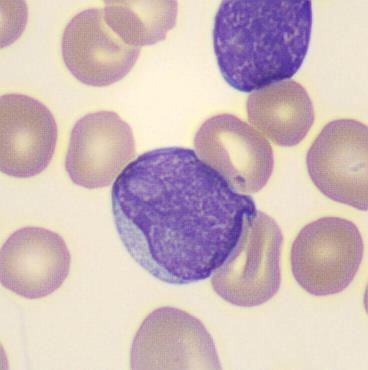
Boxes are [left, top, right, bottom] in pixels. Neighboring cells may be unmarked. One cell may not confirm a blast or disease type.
Peripheral blood smear.
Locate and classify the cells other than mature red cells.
Undifferentiated blast: [106, 143, 254, 287]
Undifferentiated blast: [209, 0, 318, 93]